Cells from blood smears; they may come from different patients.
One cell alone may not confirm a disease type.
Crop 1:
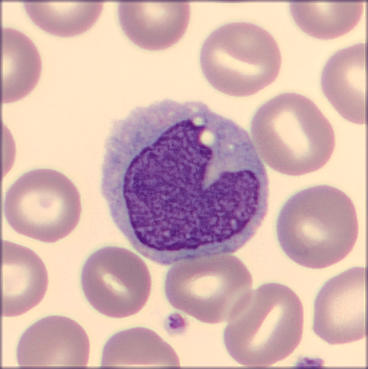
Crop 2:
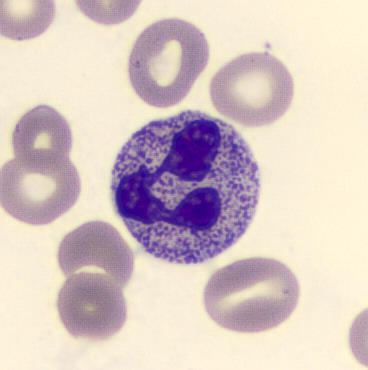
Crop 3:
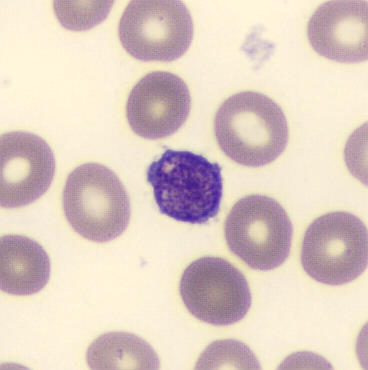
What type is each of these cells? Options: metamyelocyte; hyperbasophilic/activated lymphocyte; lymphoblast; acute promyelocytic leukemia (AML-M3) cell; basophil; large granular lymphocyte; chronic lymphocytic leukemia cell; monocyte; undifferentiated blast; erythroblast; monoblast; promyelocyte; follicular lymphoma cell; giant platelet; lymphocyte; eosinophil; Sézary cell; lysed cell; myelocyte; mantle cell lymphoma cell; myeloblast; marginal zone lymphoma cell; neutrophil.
Crop 1: monocyte
Crop 2: neutrophil
Crop 3: giant platelet